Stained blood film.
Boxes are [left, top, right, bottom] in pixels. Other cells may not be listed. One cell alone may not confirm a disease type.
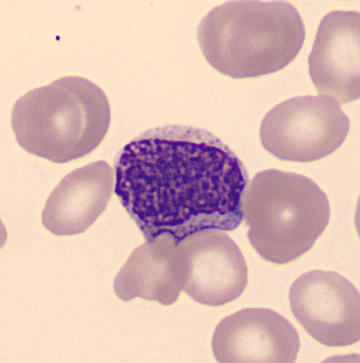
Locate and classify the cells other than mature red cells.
Myelocyte: [112, 120, 247, 252]